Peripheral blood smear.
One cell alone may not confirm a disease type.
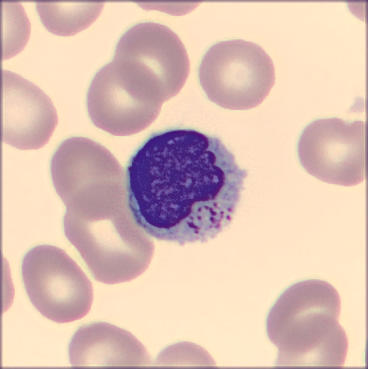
Large granular lymphocyte.